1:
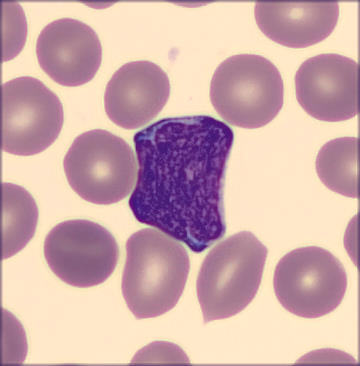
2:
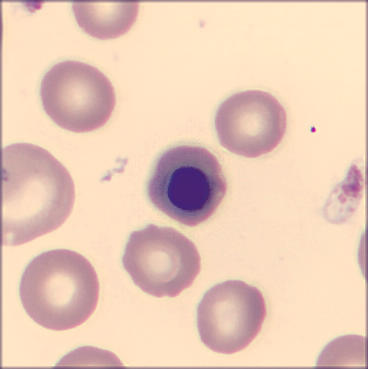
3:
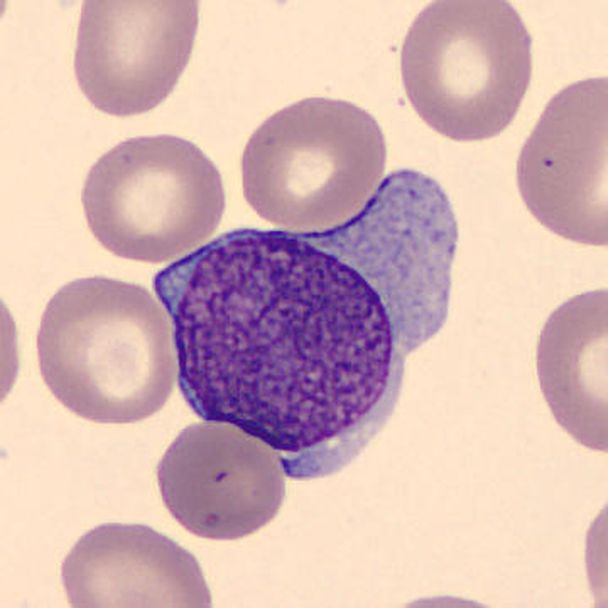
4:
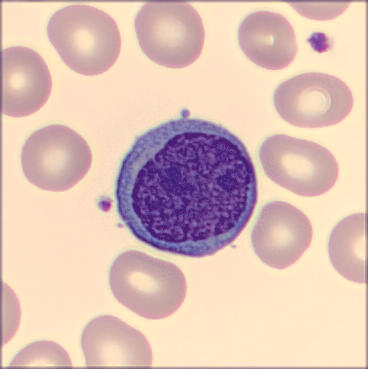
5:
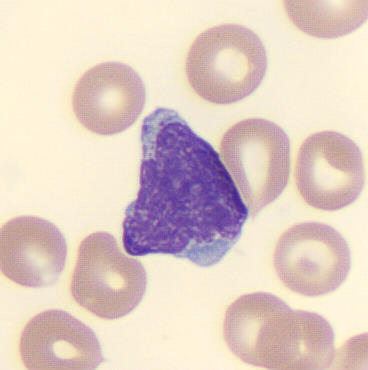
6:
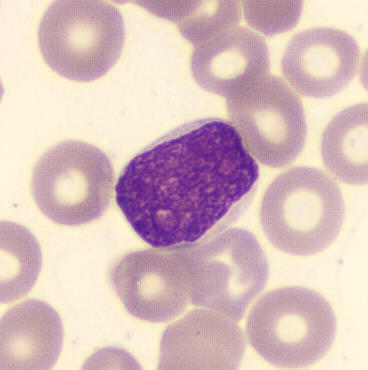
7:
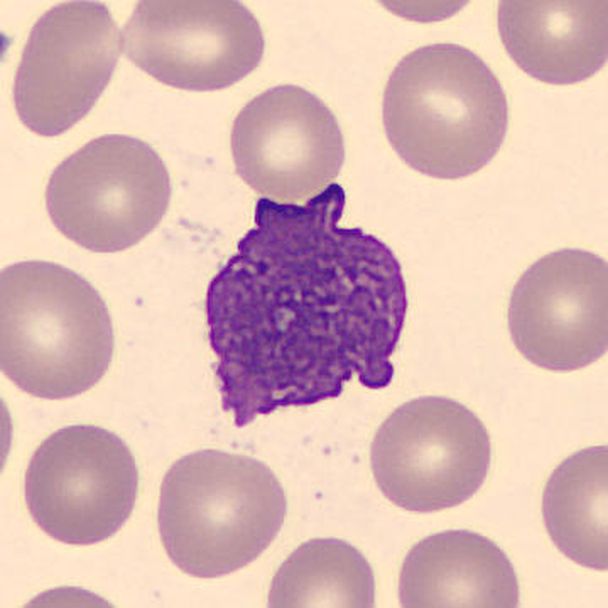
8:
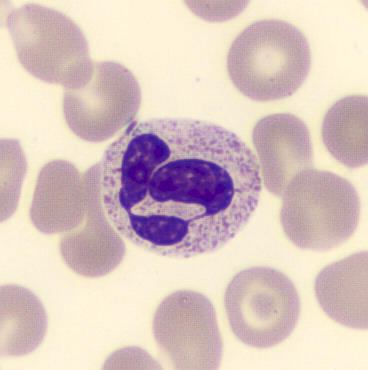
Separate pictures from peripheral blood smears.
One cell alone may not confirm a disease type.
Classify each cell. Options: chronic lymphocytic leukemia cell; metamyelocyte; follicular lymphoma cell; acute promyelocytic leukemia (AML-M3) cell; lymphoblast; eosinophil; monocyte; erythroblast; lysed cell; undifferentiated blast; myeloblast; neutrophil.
1: follicular lymphoma cell
2: erythroblast
3: myeloblast
4: chronic lymphocytic leukemia cell
5: lymphoblast
6: myeloblast
7: lysed cell
8: neutrophil